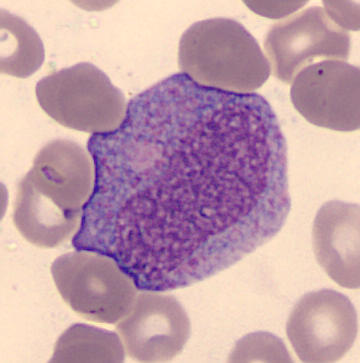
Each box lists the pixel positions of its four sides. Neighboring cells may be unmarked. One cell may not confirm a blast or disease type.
Microscope photo of a blood film.
Promyelocyte: left=79, top=69, right=287, bottom=291